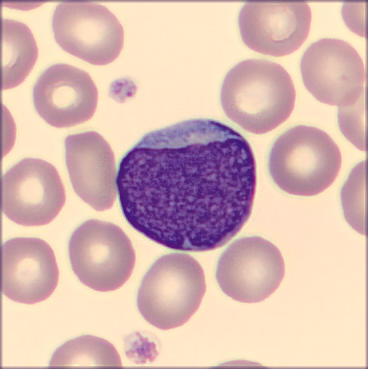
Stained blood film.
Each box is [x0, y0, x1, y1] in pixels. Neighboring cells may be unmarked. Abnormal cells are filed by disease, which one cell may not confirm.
[115, 116, 259, 254]: lymphoblast